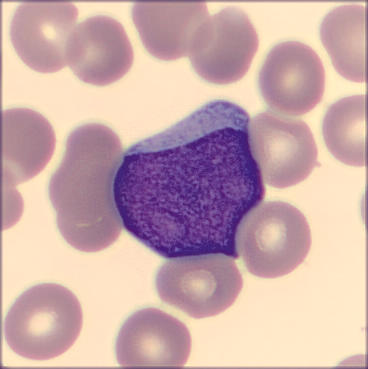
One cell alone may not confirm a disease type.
Blood smear, cell morphology.
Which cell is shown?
Myeloblast.